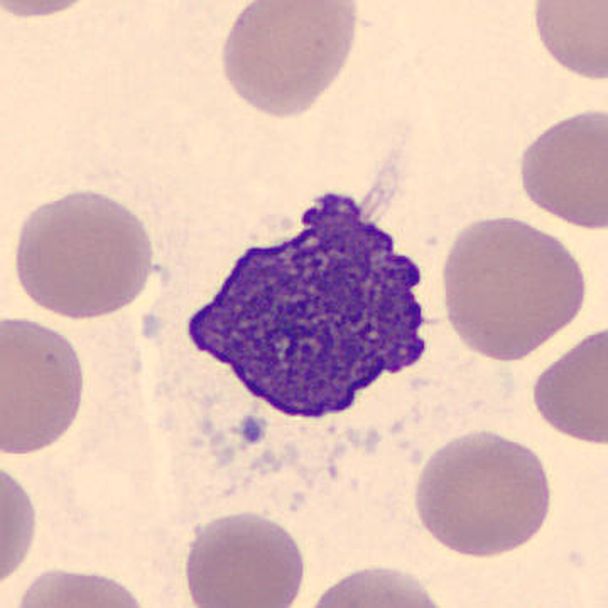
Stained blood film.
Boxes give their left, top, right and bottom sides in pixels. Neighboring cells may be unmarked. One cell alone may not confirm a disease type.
left=191, top=192, right=428, bottom=419: lysed cell